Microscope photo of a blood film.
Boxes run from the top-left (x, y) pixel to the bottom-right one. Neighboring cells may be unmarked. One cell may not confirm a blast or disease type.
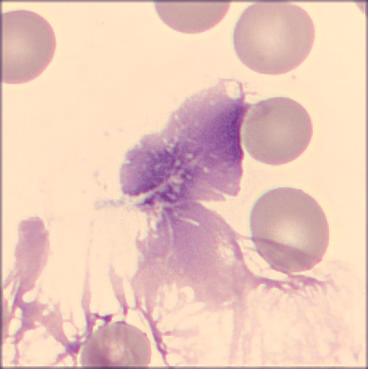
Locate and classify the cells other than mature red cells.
Lysed cell: (122, 81) to (249, 211)